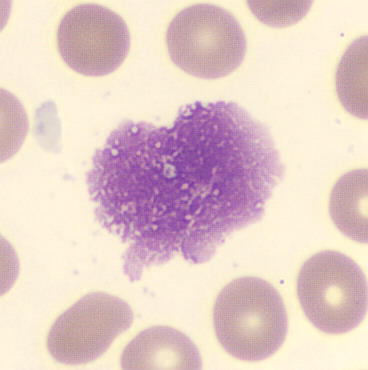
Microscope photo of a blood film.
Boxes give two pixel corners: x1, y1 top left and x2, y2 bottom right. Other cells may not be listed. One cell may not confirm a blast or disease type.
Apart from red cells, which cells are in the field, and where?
Lysed cell: x1=86 y1=98 x2=281 y2=281